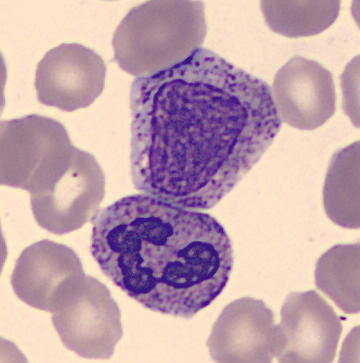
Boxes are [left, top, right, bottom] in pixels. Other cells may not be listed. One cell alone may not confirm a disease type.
Peripheral blood smear.
[126, 47, 281, 212]: myelocyte